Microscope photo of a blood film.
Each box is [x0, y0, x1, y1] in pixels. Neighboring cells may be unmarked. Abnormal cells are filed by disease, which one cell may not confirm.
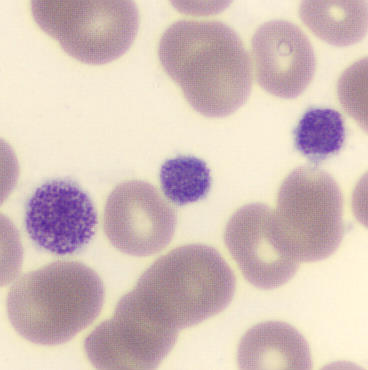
3 cells are marked: giant platelet (3).
Giant platelet: [22, 175, 98, 256]
Giant platelet: [143, 140, 211, 229]
Giant platelet: [267, 85, 349, 170]